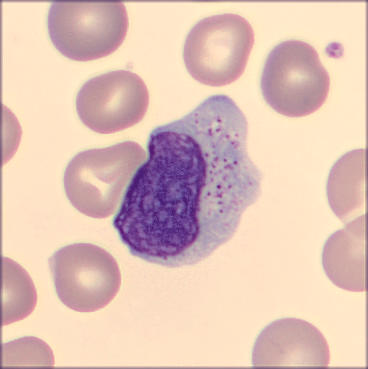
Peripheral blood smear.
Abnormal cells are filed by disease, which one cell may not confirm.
Classified as a large granular lymphocyte.